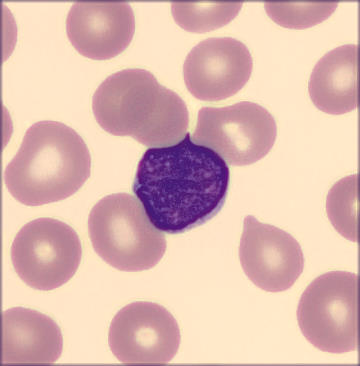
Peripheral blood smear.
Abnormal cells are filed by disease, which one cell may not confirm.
Cell type: follicular lymphoma cell.